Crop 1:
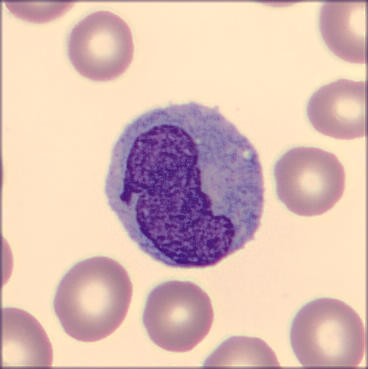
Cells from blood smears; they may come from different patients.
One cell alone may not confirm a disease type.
Monocyte.
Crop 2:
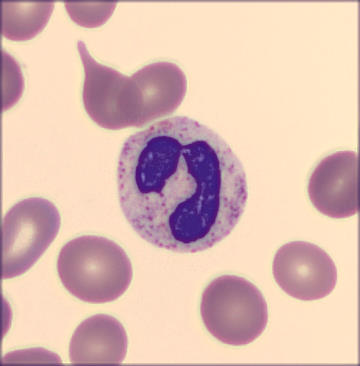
Neutrophil.
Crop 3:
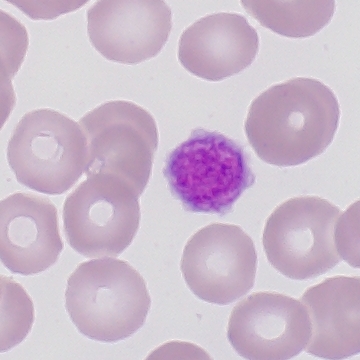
Giant platelet.
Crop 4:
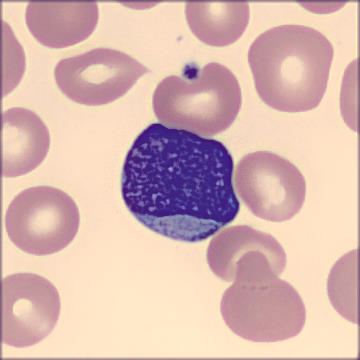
Undifferentiated blast.
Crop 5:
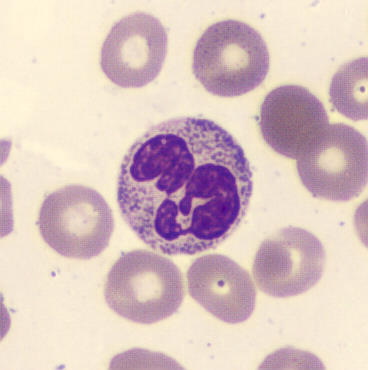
Neutrophil.
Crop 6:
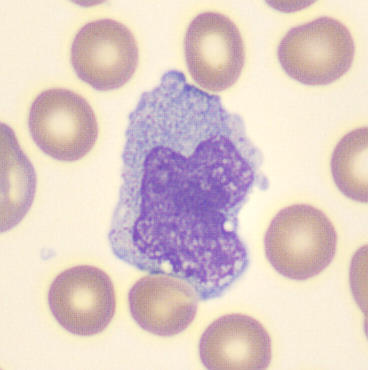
Monocyte.